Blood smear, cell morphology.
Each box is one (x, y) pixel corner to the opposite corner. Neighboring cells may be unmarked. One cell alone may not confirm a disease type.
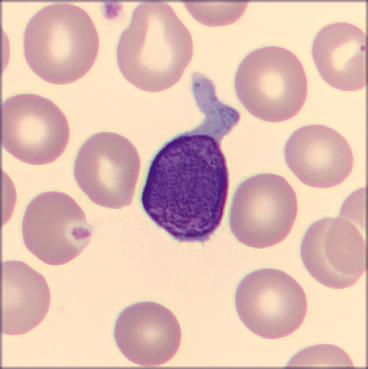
Sézary cell: (140, 107) to (235, 245)